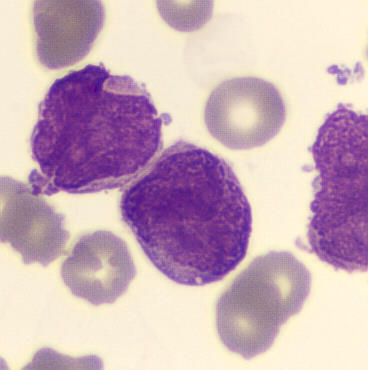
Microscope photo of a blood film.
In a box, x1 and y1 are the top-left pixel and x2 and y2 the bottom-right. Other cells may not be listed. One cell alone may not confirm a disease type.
x1=27 y1=61 x2=164 y2=196: acute promyelocytic leukemia (AML-M3) cell
x1=120 y1=139 x2=255 y2=288: acute promyelocytic leukemia (AML-M3) cell
x1=294 y1=96 x2=368 y2=255: acute promyelocytic leukemia (AML-M3) cell
3 cells are marked: acute promyelocytic leukemia (AML-M3) cell (3).